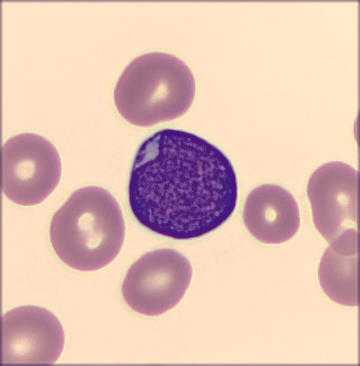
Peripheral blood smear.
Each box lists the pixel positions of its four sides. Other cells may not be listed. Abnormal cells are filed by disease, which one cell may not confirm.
left=125, top=127, right=239, bottom=241: lymphoblast